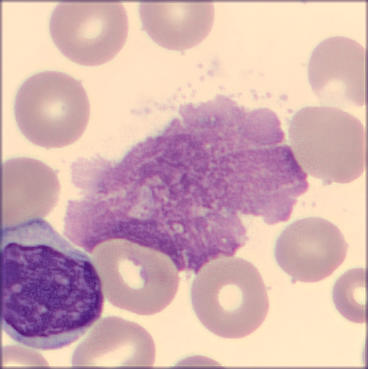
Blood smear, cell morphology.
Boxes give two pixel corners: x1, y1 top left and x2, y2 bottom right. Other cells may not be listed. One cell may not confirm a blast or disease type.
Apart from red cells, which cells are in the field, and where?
Marginal zone lymphoma cell: x1=0 y1=234 x2=89 y2=350
Lysed cell: x1=72 y1=101 x2=305 y2=274